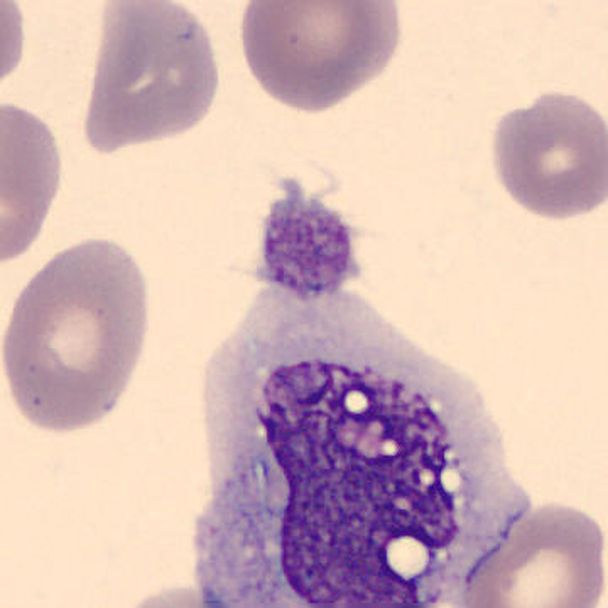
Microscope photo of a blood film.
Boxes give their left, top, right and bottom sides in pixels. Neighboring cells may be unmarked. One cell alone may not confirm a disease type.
Monocyte: left=192, top=287, right=519, bottom=606